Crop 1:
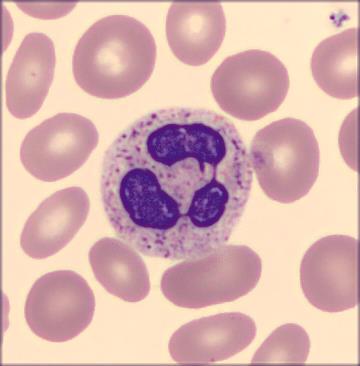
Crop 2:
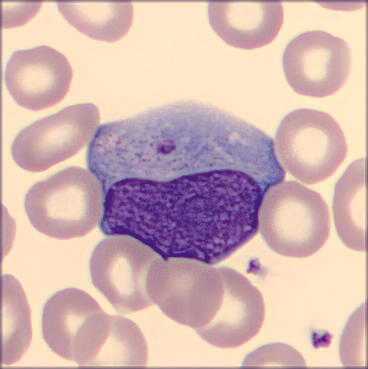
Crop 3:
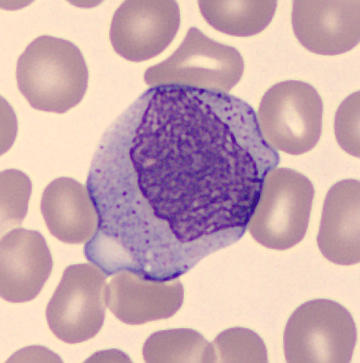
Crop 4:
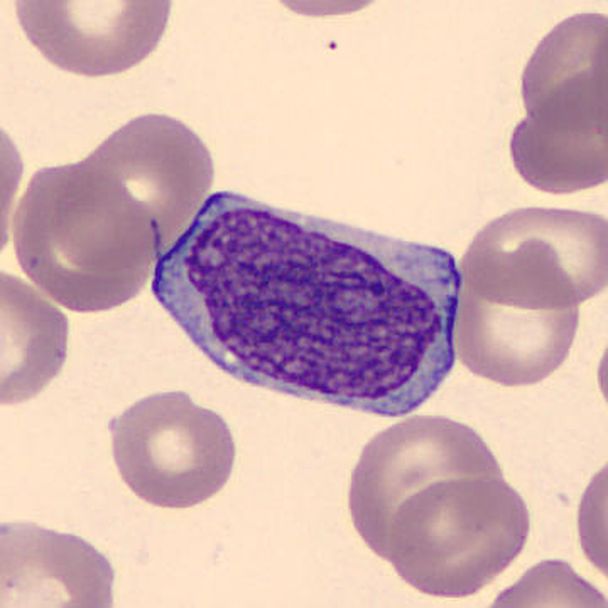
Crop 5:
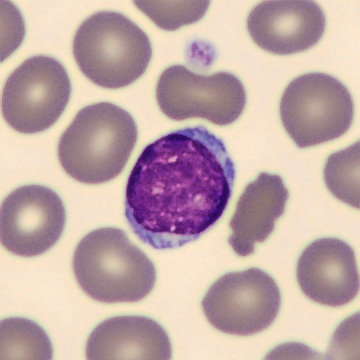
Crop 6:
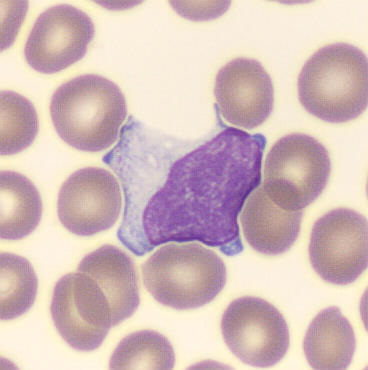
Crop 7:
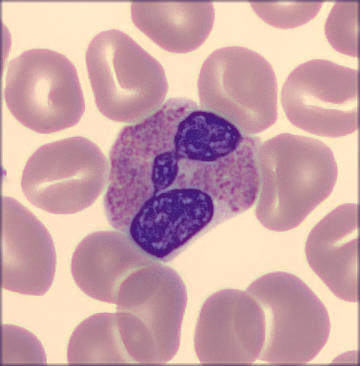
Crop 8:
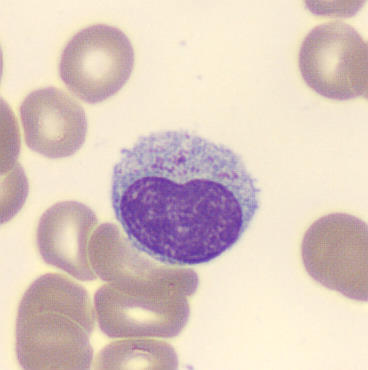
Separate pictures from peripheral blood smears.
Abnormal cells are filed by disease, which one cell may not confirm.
Crop 1: neutrophil
Crop 2: hyperbasophilic/activated lymphocyte
Crop 3: monocyte
Crop 4: myeloblast
Crop 5: follicular lymphoma cell
Crop 6: hyperbasophilic/activated lymphocyte
Crop 7: eosinophil
Crop 8: large granular lymphocyte